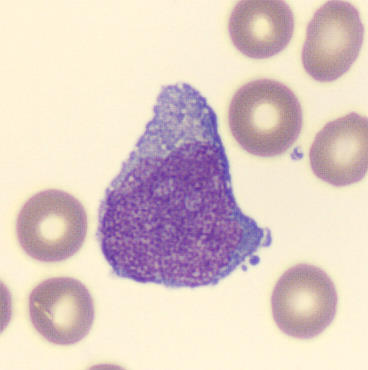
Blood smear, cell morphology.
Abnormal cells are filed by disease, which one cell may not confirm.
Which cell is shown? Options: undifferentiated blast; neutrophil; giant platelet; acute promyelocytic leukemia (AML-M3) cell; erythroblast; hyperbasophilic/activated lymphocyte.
Undifferentiated blast.